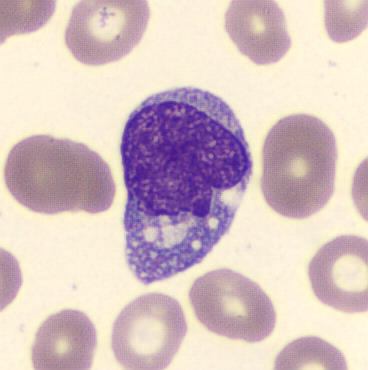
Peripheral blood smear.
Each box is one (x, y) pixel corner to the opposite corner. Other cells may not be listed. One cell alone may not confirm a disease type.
(115, 82) to (255, 285): monocyte